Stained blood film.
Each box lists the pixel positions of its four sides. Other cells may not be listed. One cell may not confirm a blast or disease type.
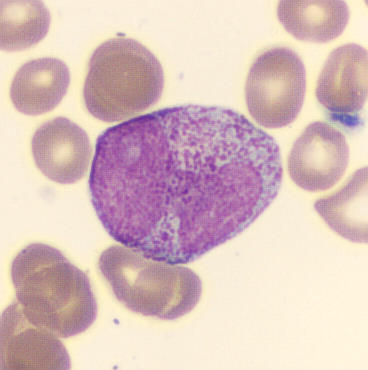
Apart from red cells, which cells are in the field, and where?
Acute promyelocytic leukemia (AML-M3) cell: left=86, top=96, right=287, bottom=268